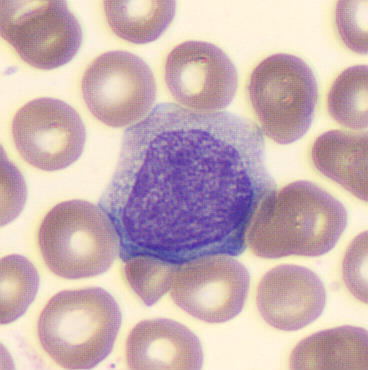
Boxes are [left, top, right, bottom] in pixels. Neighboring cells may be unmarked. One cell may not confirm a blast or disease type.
Microscope photo of a blood film.
[96, 100, 273, 301]: myelocyte